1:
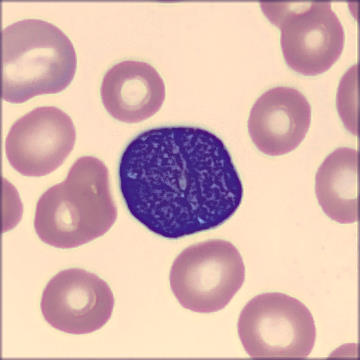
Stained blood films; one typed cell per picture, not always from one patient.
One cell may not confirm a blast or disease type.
Acute promyelocytic leukemia (AML-M3) cell.
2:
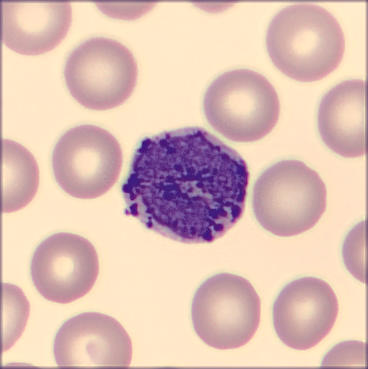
Basophil.
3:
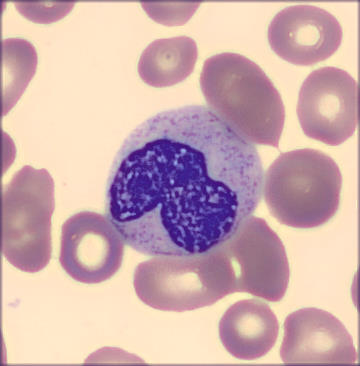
Metamyelocyte.
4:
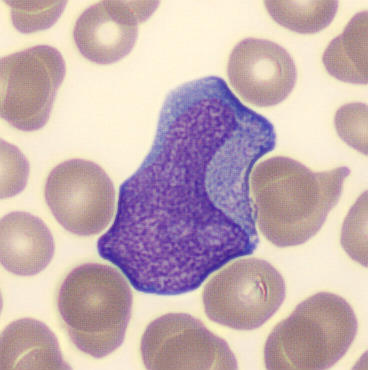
Myeloblast.